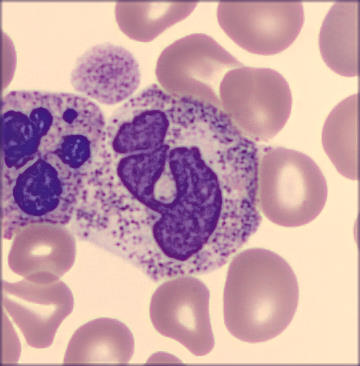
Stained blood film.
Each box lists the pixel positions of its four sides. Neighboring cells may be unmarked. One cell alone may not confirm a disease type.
left=79, top=81, right=258, bottom=280: neutrophil